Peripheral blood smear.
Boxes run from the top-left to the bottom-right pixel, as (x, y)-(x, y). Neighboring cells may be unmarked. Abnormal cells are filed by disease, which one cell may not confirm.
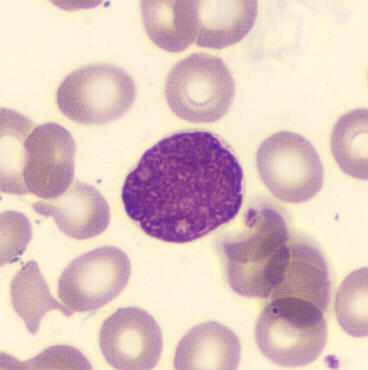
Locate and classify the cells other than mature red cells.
Lymphoblast: (121, 127)-(245, 246)